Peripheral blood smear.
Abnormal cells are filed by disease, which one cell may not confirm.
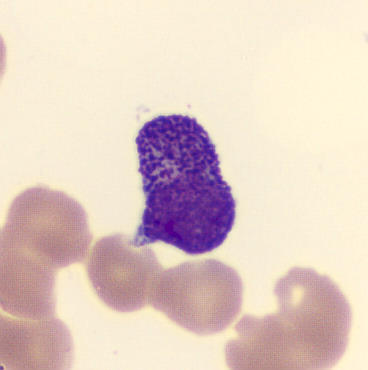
Acute promyelocytic leukemia (AML-M3) cell.